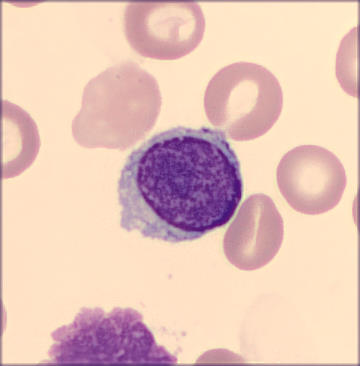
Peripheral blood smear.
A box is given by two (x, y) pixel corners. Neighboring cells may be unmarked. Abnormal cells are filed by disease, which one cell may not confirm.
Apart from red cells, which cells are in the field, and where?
Chronic lymphocytic leukemia cell: (42, 305)-(182, 365)
Chronic lymphocytic leukemia cell: (116, 124)-(243, 245)